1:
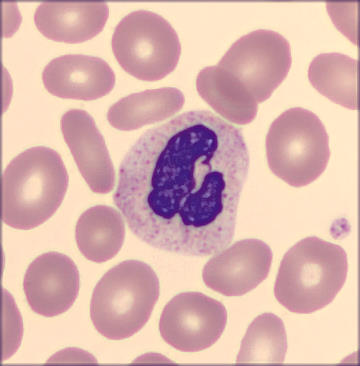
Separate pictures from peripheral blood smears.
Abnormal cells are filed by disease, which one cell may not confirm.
Neutrophil.
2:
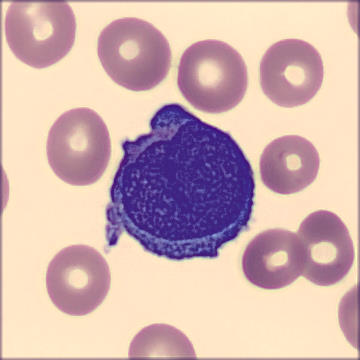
Acute promyelocytic leukemia (AML-M3) cell.
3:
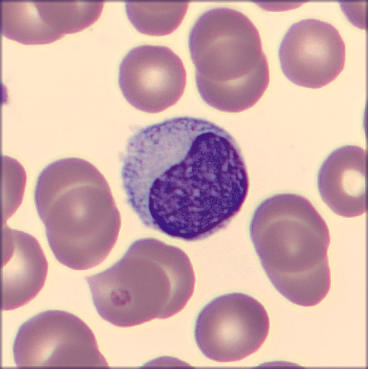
Large granular lymphocyte.
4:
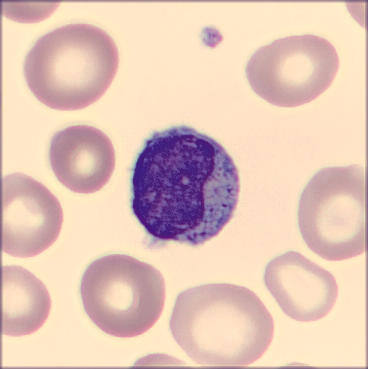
Large granular lymphocyte.
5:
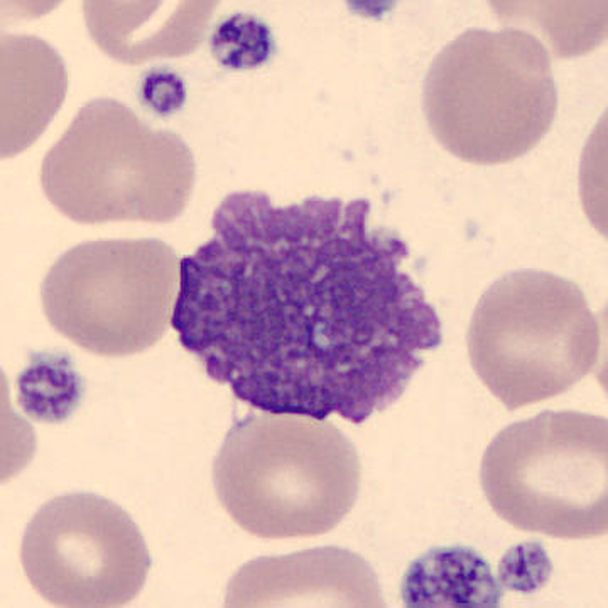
Lysed cell.
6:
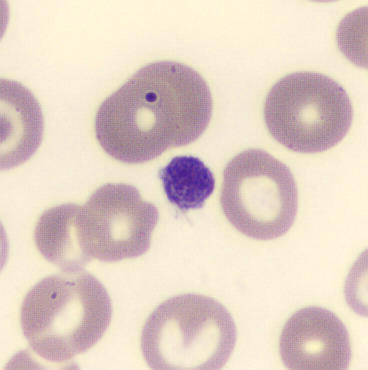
Giant platelet.
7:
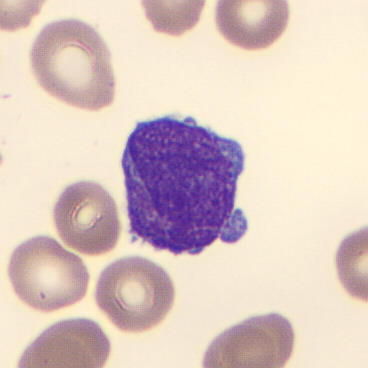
Acute promyelocytic leukemia (AML-M3) cell.
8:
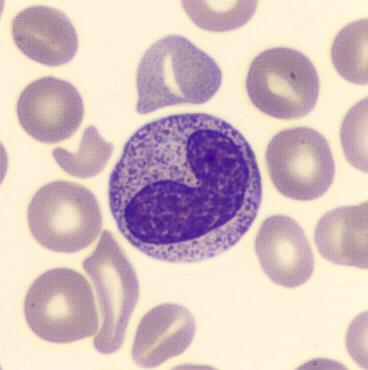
Metamyelocyte.